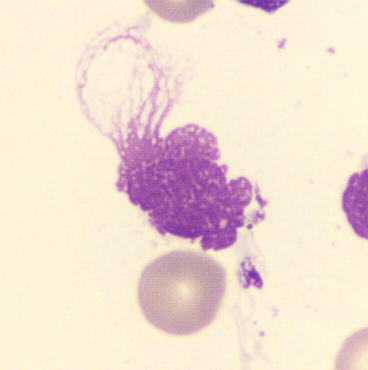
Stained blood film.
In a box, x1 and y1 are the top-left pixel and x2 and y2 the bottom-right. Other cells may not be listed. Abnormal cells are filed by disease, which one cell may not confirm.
x1=115 y1=120 x2=262 y2=251: lysed cell